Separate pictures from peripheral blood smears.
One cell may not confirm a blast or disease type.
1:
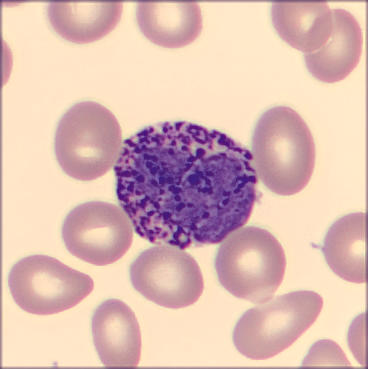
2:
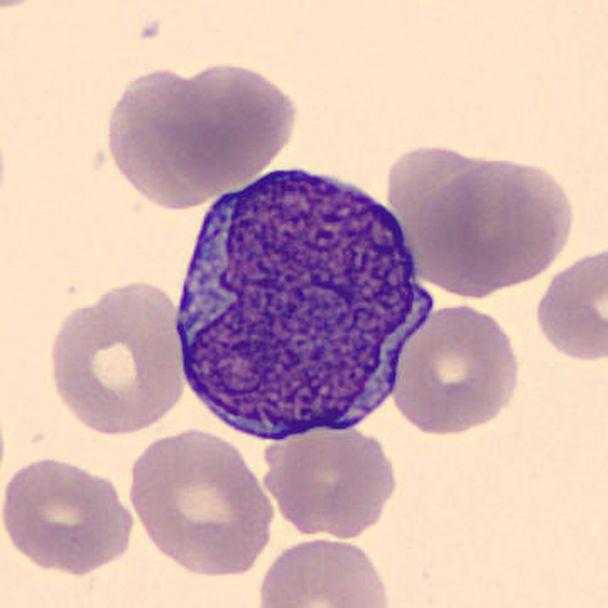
1: basophil
2: myeloblast